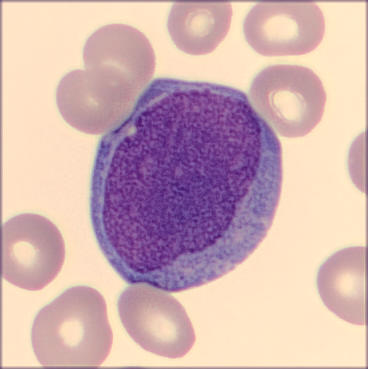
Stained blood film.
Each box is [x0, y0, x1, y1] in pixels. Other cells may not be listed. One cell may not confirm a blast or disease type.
Monoblast: [87, 72, 284, 292]